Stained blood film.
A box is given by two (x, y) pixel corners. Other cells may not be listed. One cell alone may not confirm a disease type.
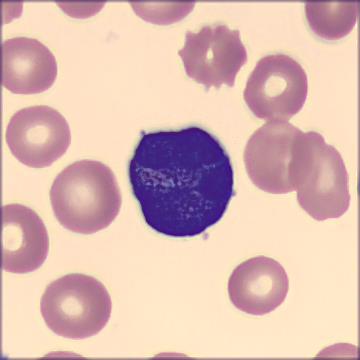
Acute promyelocytic leukemia (AML-M3) cell: (126, 121)-(236, 238)